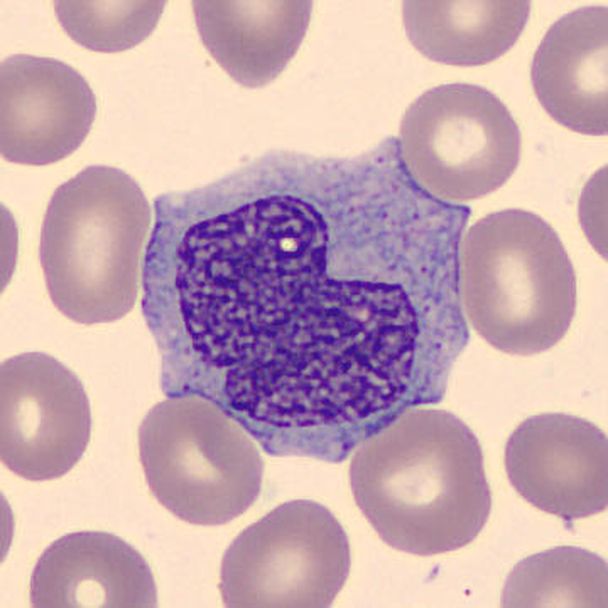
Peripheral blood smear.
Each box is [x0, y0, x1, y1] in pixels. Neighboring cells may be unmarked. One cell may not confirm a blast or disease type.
Monocyte: [138, 136, 477, 464]